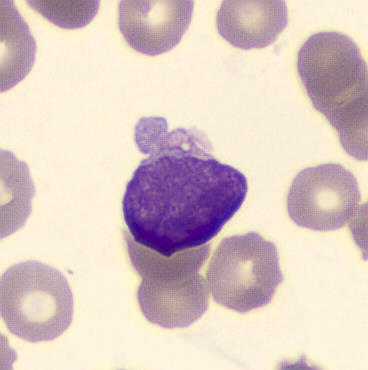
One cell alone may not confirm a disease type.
Microscope photo of a blood film.
Acute promyelocytic leukemia (AML-M3) cell.